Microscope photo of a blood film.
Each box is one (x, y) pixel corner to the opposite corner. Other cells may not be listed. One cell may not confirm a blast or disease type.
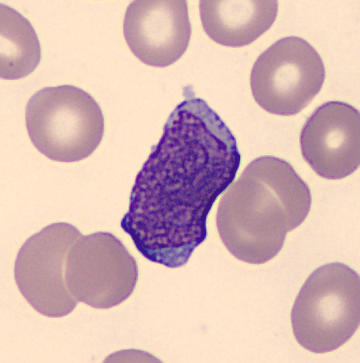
Lymphoblast: (121, 97) to (242, 268)